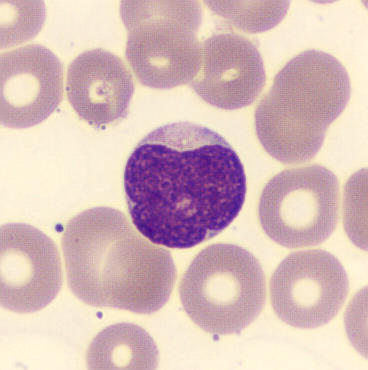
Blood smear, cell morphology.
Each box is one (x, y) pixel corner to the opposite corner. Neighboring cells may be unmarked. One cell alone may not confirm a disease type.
Myeloblast: (121, 120) to (249, 249)